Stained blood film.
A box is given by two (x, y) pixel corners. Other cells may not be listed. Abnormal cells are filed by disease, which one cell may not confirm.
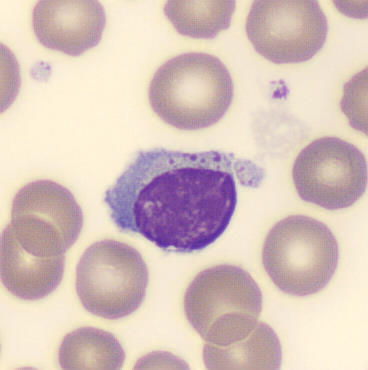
(104, 140)-(240, 255): large granular lymphocyte